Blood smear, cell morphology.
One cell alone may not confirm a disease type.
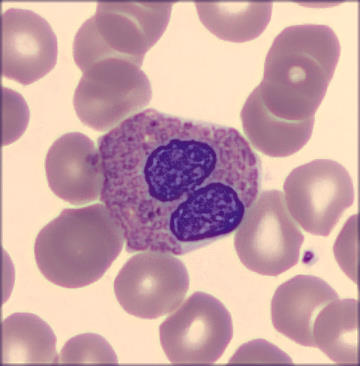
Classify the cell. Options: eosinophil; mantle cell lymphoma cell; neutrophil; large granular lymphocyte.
This is an eosinophil.